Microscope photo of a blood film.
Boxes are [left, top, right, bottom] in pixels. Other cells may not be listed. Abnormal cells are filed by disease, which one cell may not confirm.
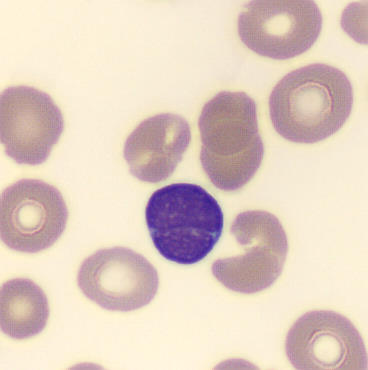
Follicular lymphoma cell: [142, 180, 226, 265]